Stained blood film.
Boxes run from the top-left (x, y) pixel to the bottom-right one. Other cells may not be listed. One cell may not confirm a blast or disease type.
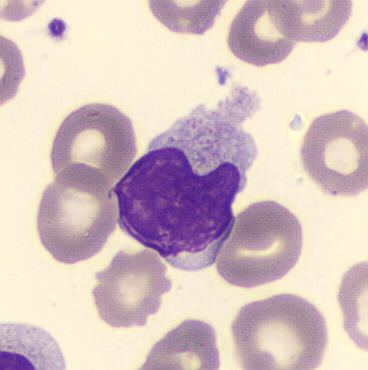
Large granular lymphocyte: (114, 107) to (257, 272)